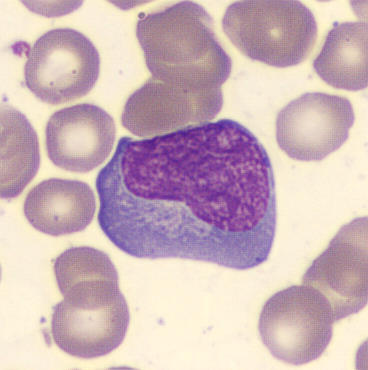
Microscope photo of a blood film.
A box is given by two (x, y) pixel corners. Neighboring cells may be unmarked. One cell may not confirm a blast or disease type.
Hyperbasophilic/activated lymphocyte: (92, 115)-(281, 272)